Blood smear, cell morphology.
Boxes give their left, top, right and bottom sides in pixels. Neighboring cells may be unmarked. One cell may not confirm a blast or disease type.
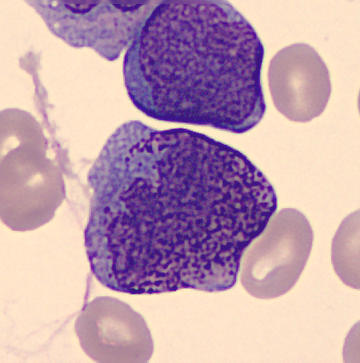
Myeloblast: left=70, top=119, right=280, bottom=294
Myeloblast: left=120, top=0, right=268, bottom=136